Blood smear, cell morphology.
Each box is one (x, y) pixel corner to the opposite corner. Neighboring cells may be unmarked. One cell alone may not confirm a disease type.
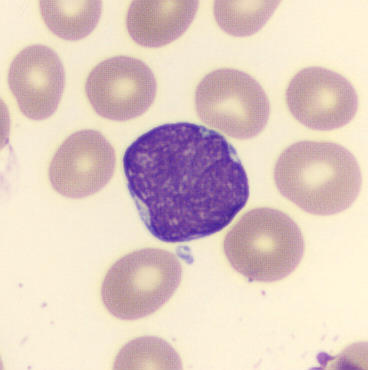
Mantle cell lymphoma cell: (122, 118) to (250, 244)